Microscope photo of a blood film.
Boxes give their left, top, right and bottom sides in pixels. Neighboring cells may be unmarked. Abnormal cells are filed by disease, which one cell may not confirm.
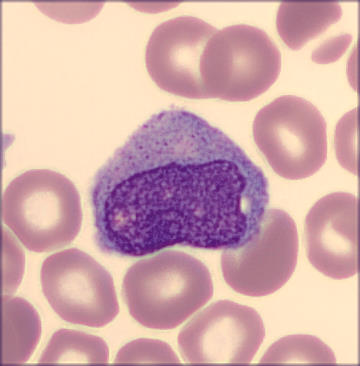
Monocyte: left=89, top=105, right=266, bottom=259